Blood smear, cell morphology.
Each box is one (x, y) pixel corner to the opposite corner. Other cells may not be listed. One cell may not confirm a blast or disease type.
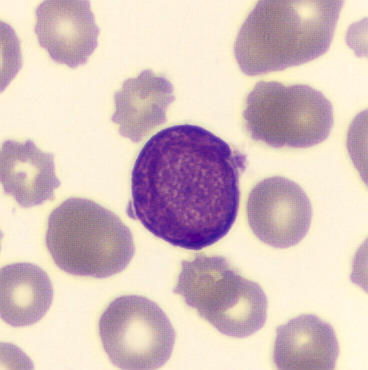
(127, 121) to (247, 252): acute promyelocytic leukemia (AML-M3) cell